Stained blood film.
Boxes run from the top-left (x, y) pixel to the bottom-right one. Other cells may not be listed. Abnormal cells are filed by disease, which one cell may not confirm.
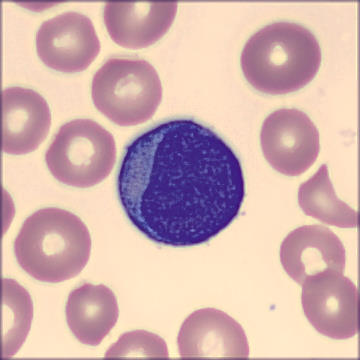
Undifferentiated blast: (114, 115) to (248, 250)